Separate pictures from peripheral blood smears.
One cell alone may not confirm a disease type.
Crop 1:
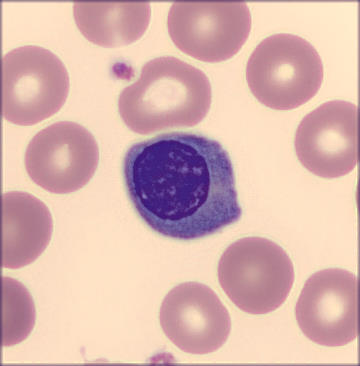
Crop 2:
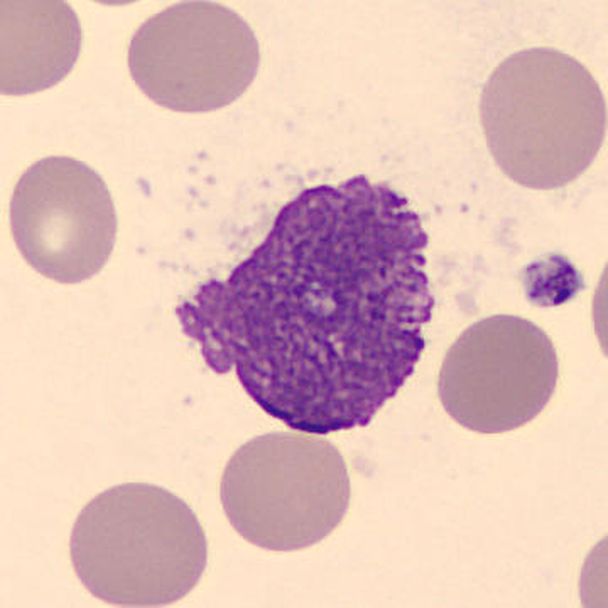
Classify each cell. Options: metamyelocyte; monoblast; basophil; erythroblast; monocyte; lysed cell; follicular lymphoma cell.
Crop 1: erythroblast
Crop 2: lysed cell